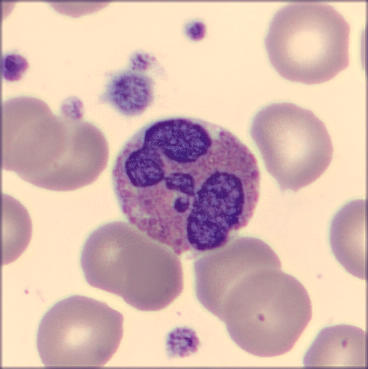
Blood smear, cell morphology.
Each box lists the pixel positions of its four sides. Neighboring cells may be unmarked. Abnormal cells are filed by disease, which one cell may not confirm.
left=111, top=114, right=260, bottom=256: eosinophil